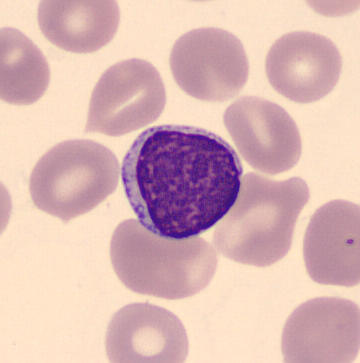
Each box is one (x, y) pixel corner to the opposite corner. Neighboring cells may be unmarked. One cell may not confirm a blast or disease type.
Blood smear, cell morphology.
Chronic lymphocytic leukemia cell: (123, 122) to (240, 240)